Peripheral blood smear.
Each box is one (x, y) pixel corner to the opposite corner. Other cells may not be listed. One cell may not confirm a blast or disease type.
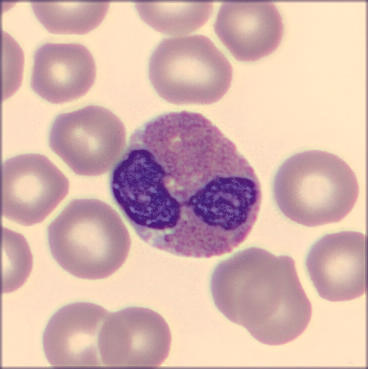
(108, 108) to (262, 258): eosinophil